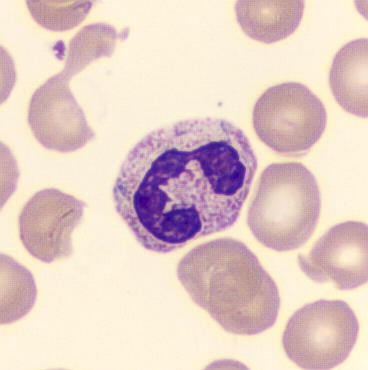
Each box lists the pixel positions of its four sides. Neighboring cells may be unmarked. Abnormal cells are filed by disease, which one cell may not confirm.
Blood smear, cell morphology.
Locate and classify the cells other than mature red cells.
Neutrophil: left=112, top=115, right=259, bottom=256